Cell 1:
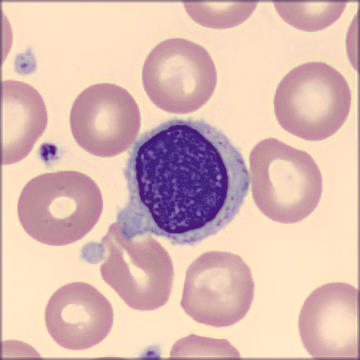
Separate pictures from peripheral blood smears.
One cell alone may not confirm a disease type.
Large granular lymphocyte.
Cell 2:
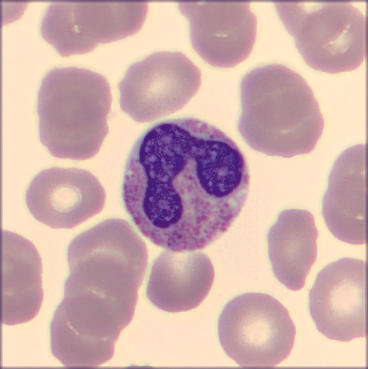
Eosinophil.